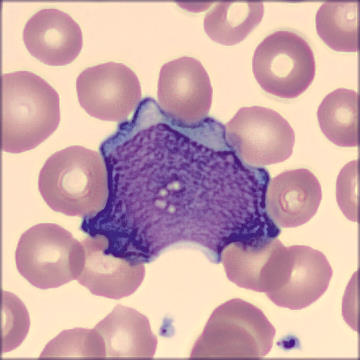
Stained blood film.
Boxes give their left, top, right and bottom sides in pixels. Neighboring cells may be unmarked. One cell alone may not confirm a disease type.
Lymphoblast: left=77, top=98, right=280, bottom=266